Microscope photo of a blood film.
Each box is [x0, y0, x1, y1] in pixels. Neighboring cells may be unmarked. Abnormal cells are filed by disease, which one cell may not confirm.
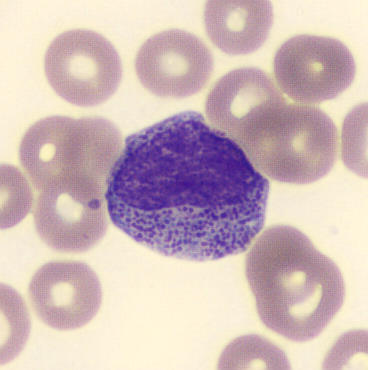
Promyelocyte: [103, 108, 270, 264]